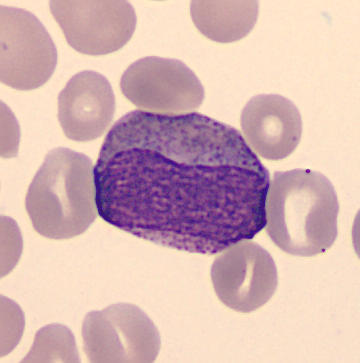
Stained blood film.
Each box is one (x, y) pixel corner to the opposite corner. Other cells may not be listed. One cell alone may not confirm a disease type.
(90, 102) to (270, 255): promyelocyte